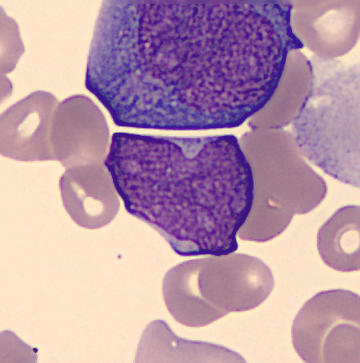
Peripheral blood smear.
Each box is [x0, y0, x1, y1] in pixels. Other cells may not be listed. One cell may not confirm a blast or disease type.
Myeloblast: [82, 0, 306, 130]
Myeloblast: [103, 132, 256, 256]
Myeloblast: [293, 61, 359, 188]
3 cells are marked: myeloblast (3).